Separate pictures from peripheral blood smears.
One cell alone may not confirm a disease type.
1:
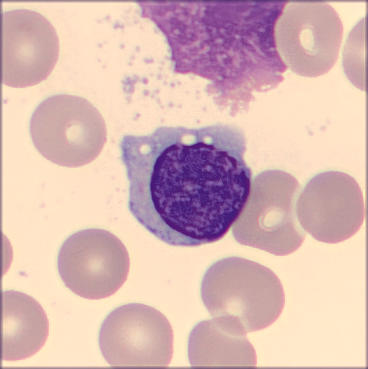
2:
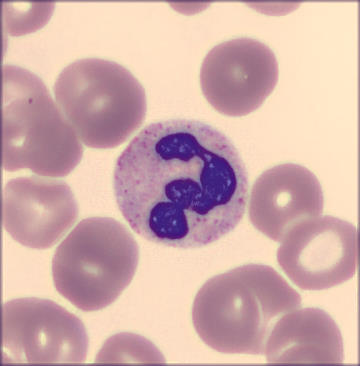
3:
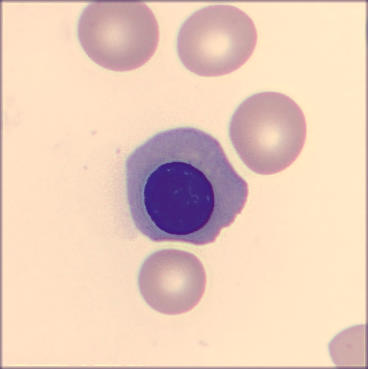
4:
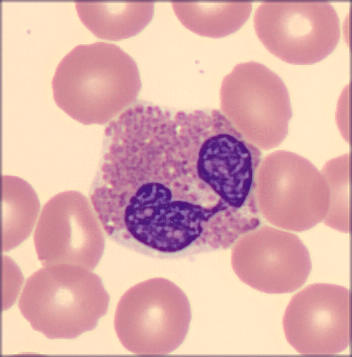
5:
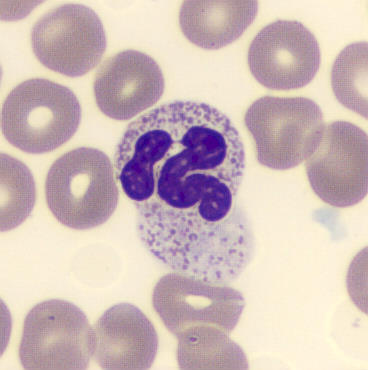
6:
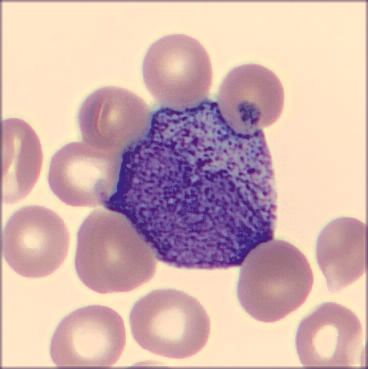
1: chronic lymphocytic leukemia cell
2: neutrophil
3: erythroblast
4: eosinophil
5: neutrophil
6: myelocyte